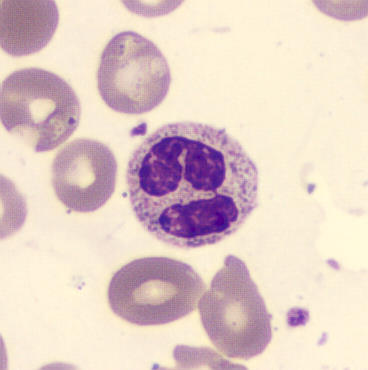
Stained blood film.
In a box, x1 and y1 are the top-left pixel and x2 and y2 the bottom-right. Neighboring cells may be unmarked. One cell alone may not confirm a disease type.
Neutrophil: x1=124 y1=117 x2=261 y2=252